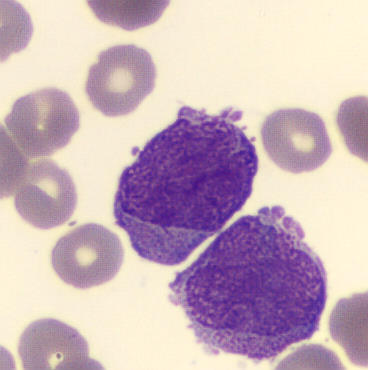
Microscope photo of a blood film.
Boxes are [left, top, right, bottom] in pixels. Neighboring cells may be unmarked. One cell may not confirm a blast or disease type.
Acute promyelocytic leukemia (AML-M3) cell: [112, 105, 260, 267]
Acute promyelocytic leukemia (AML-M3) cell: [167, 206, 331, 362]